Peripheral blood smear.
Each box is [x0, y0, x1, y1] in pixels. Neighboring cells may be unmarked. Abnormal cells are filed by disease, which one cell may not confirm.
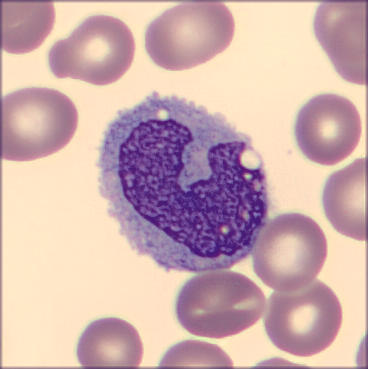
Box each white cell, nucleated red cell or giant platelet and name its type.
Monocyte: [96, 90, 270, 277]